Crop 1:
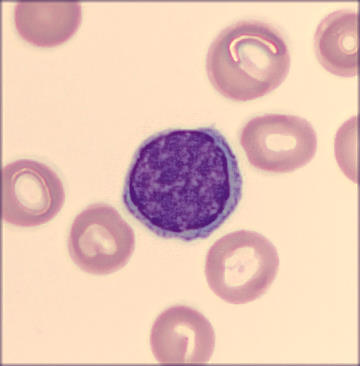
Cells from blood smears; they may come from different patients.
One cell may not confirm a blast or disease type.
Chronic lymphocytic leukemia cell.
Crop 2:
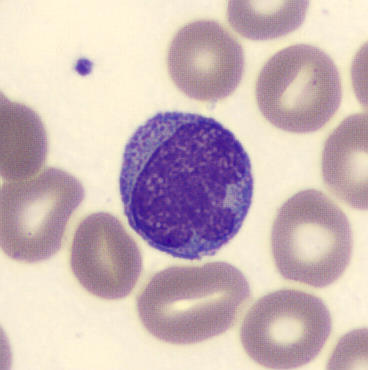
Monocyte.